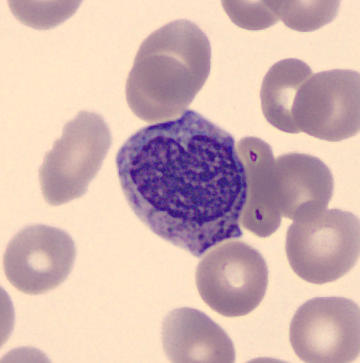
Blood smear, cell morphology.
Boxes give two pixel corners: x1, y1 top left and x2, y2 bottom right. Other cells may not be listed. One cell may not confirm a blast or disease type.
Myelocyte: x1=113 y1=109 x2=250 y2=257